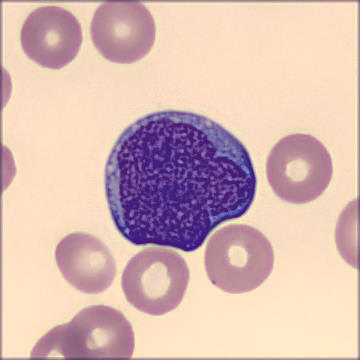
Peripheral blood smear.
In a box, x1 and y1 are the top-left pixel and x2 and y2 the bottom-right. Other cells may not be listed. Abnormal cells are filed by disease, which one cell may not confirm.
Undifferentiated blast: x1=102 y1=104 x2=255 y2=253